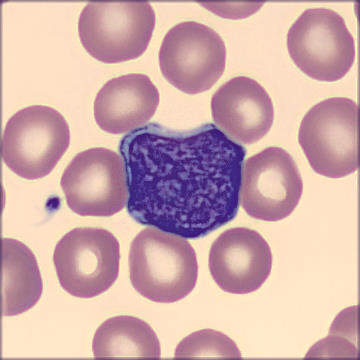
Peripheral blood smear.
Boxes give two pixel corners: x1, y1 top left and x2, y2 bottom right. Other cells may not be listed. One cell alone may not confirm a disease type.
x1=120 y1=119 x2=246 y2=241: chronic lymphocytic leukemia cell